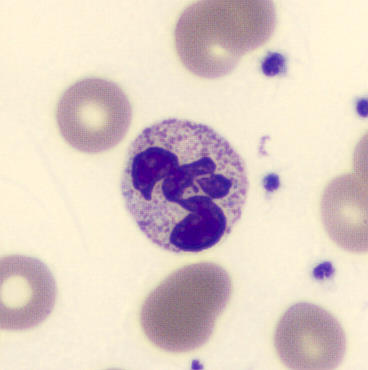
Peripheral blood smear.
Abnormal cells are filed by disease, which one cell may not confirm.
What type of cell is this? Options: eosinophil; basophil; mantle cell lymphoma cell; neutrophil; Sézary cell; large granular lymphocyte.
The cell is a neutrophil.